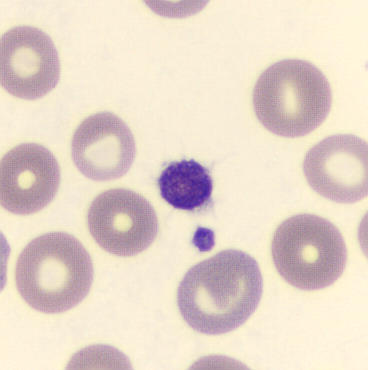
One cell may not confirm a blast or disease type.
Stained blood film.
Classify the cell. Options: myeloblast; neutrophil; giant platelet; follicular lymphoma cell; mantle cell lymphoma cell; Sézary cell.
This is a giant platelet.